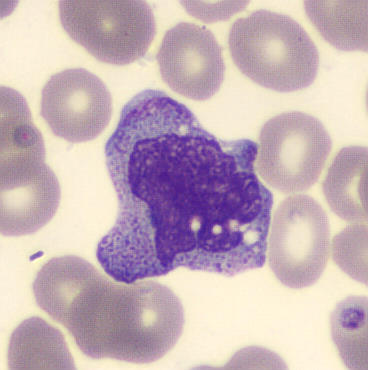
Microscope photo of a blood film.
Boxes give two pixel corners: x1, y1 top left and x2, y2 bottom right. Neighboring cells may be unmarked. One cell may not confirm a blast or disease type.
Monocyte: x1=97 y1=90 x2=272 y2=283